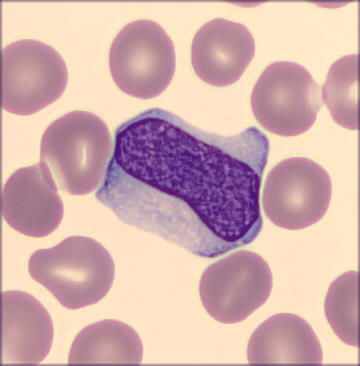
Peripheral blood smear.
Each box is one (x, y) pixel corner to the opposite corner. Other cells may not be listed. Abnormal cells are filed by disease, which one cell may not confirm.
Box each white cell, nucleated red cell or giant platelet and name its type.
Hyperbasophilic/activated lymphocyte: (95, 105) to (270, 258)